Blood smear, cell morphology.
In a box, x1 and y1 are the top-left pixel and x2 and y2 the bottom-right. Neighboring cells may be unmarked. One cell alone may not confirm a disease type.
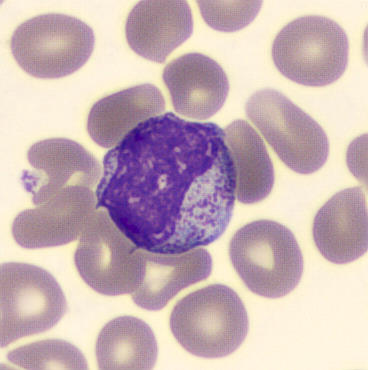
Myelocyte: x1=96 y1=109 x2=239 y2=258